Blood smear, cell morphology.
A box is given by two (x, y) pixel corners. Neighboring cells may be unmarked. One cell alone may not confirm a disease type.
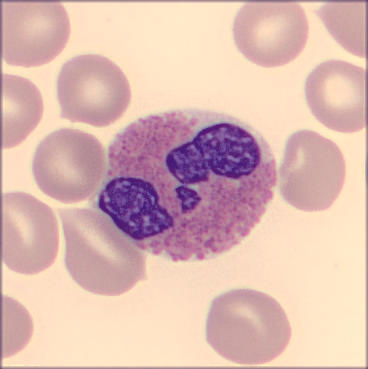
(97, 104)-(277, 261): eosinophil